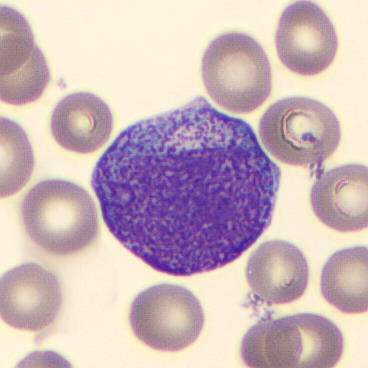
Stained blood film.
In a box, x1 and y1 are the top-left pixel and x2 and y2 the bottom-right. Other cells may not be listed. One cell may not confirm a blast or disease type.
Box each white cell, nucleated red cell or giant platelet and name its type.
Promyelocyte: x1=88 y1=93 x2=283 y2=278